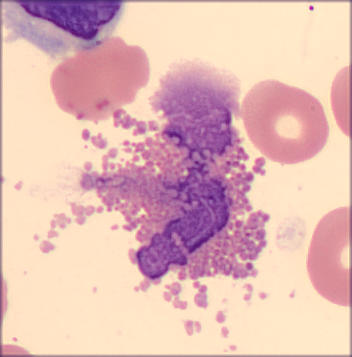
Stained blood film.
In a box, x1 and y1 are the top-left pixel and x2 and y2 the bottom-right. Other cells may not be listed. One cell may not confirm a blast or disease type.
Eosinophil: x1=2 y1=0 x2=130 y2=57
Eosinophil: x1=117 y1=65 x2=263 y2=278